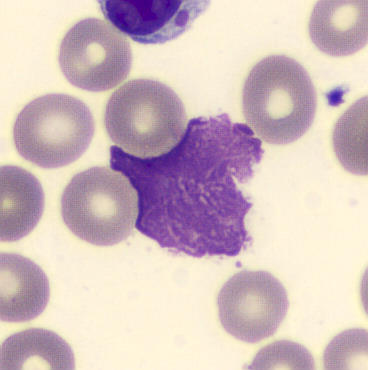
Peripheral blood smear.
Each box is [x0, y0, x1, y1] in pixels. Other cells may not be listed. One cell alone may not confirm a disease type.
Lysed cell: [111, 114, 265, 262]